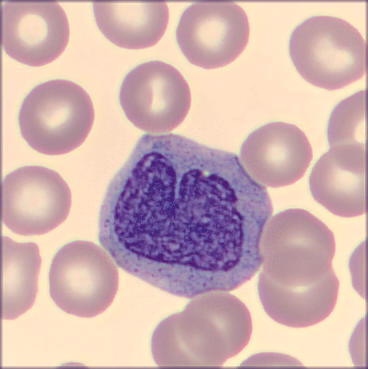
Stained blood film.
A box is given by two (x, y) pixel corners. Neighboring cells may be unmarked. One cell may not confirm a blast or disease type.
Monocyte: (94, 131)-(272, 299)